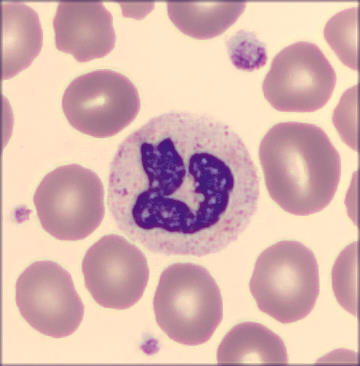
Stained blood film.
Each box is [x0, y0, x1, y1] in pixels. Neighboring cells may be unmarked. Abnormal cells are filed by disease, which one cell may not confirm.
[106, 109, 259, 259]: neutrophil